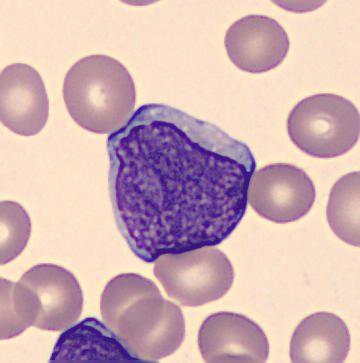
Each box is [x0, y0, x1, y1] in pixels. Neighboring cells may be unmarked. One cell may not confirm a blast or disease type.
Stained blood film.
[102, 102, 254, 263]: lymphoblast